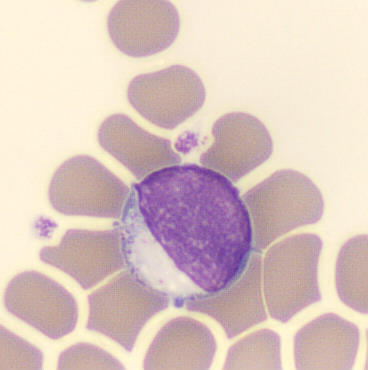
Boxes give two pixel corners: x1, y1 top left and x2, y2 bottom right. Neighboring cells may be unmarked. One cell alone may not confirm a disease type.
Blood smear, cell morphology.
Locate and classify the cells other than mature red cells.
Large granular lymphocyte: x1=120 y1=161 x2=254 y2=310